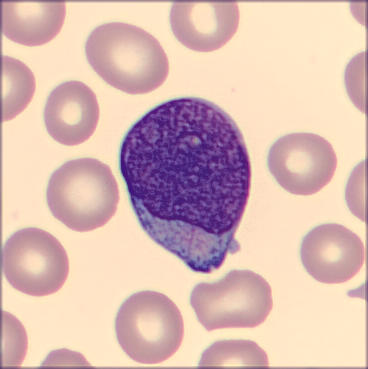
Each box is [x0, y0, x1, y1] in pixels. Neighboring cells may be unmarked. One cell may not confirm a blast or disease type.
Microscope photo of a blood film.
[115, 97, 254, 274]: lymphoblast